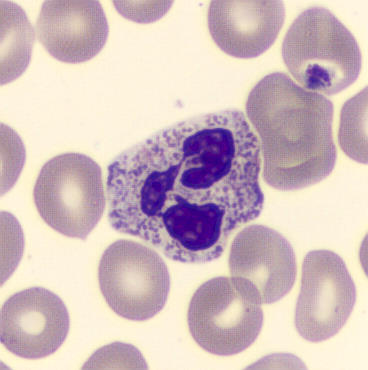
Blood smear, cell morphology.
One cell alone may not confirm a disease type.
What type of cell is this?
Neutrophil.